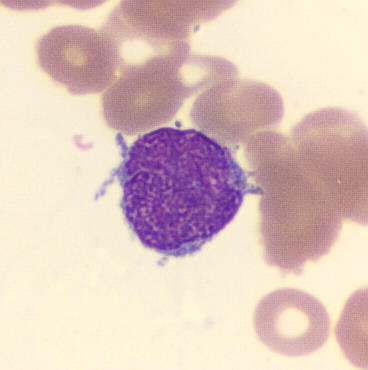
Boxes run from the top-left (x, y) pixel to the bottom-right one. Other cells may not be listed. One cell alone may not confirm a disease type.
Peripheral blood smear.
(114, 124) to (247, 259): acute promyelocytic leukemia (AML-M3) cell